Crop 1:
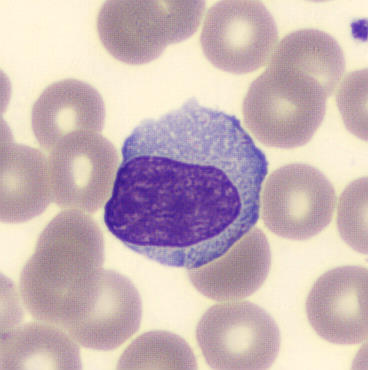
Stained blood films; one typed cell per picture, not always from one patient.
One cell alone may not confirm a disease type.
Hyperbasophilic/activated lymphocyte.
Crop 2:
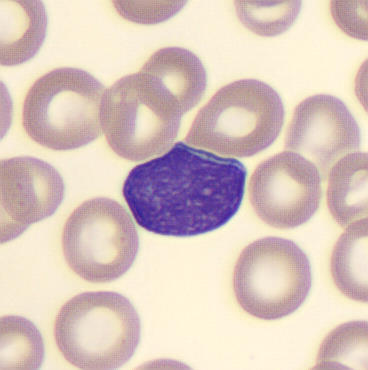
Lymphoblast.